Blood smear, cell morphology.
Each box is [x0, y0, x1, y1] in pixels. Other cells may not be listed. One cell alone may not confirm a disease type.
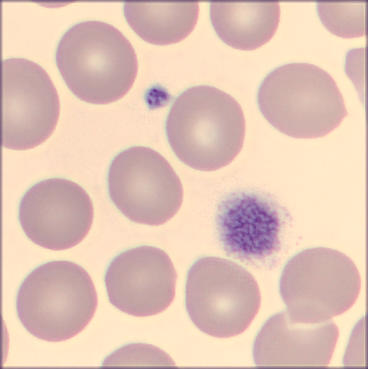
Giant platelet: [214, 179, 284, 276]